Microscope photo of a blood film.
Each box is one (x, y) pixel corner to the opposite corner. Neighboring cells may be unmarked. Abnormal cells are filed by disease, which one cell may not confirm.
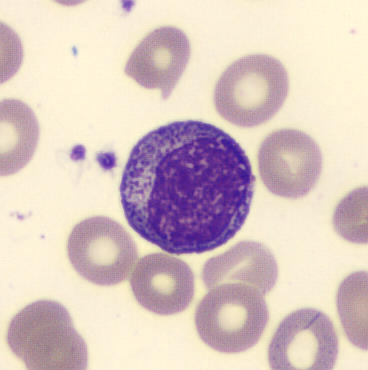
Myelocyte: (118, 117) to (259, 258)